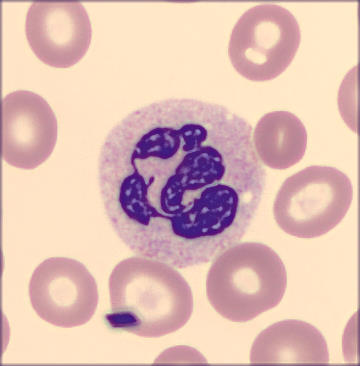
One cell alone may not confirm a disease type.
Stained blood film.
Cell type: neutrophil.